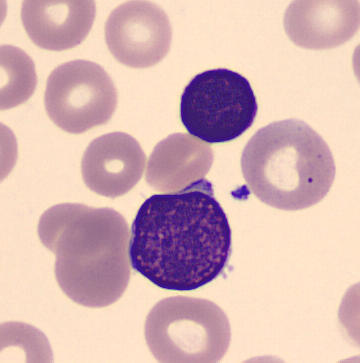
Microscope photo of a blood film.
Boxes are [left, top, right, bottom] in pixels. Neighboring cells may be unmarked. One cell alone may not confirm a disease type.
Lymphocyte: [128, 174, 233, 291]
Lymphocyte: [176, 66, 258, 143]